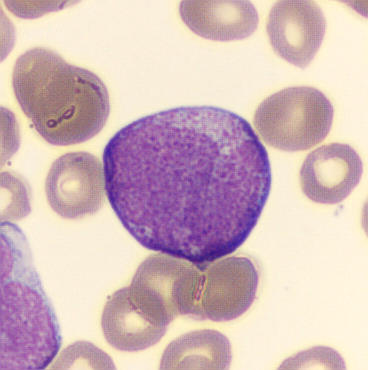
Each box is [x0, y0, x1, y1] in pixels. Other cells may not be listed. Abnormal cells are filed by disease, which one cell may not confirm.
Peripheral blood smear.
Acute promyelocytic leukemia (AML-M3) cell: [99, 99, 275, 263]